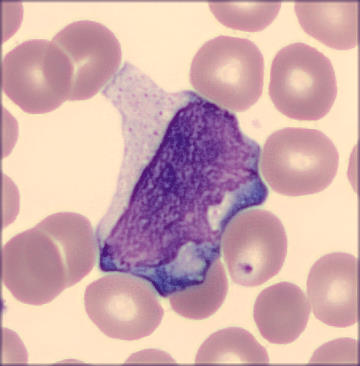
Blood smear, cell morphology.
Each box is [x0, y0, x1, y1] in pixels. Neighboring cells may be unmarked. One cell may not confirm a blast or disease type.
Hyperbasophilic/activated lymphocyte: [97, 84, 265, 318]